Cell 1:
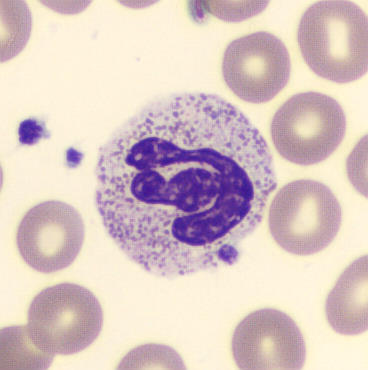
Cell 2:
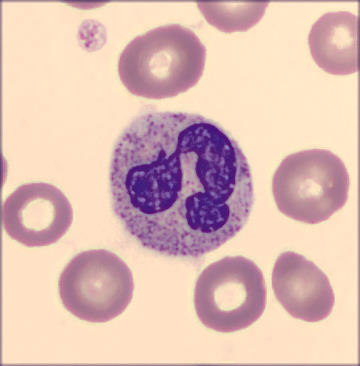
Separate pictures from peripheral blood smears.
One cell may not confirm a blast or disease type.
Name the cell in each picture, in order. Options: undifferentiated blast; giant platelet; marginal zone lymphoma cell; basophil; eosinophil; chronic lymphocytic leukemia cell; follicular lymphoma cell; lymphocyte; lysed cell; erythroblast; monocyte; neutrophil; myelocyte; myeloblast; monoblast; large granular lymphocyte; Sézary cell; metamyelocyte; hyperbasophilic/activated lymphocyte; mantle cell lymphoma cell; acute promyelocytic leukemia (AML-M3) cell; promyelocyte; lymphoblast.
Cell 1: neutrophil
Cell 2: neutrophil